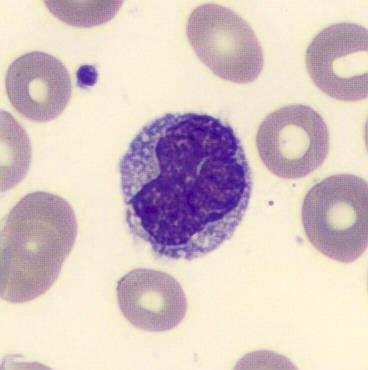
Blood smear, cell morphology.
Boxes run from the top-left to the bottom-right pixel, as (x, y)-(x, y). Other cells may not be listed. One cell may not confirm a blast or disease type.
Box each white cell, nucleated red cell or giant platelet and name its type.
Monocyte: (116, 107)-(255, 262)